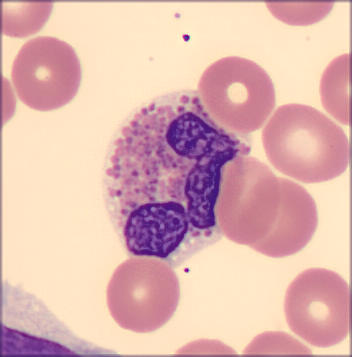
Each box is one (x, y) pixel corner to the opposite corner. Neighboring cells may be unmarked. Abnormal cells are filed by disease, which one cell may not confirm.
Microscope photo of a blood film.
(0, 278) to (119, 356): eosinophil
(98, 89) to (248, 271): eosinophil